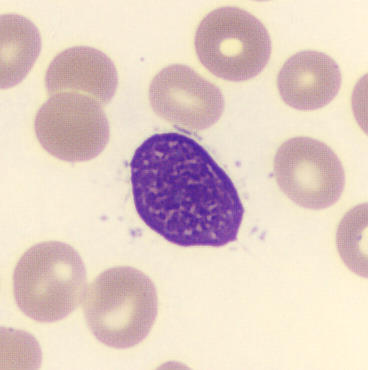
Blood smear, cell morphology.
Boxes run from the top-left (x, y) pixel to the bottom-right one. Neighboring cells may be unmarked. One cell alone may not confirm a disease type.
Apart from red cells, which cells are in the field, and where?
Lysed cell: (128, 126) to (245, 251)